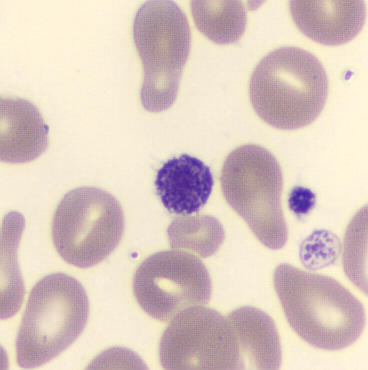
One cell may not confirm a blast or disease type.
Microscope photo of a blood film.
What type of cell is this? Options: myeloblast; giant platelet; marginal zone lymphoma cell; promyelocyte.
The cell is a giant platelet.